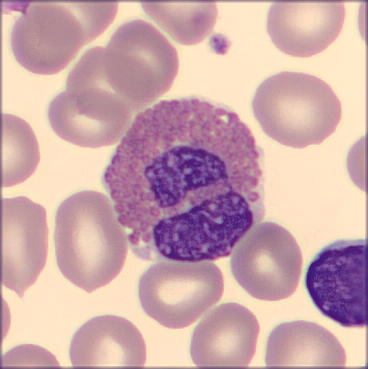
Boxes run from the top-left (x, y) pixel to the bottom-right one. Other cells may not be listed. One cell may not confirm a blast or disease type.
Stained blood film.
Eosinophil: (102, 95) to (266, 264)
Lymphocyte: (289, 227) to (368, 336)